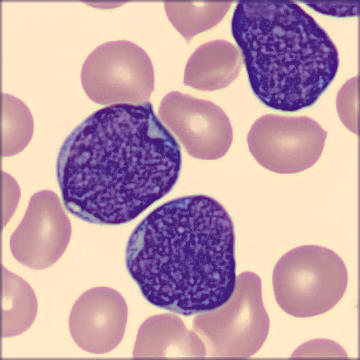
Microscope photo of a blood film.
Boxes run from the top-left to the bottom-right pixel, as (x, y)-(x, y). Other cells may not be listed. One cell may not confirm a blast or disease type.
Undifferentiated blast: (54, 101)-(183, 225)
Undifferentiated blast: (124, 192)-(238, 315)
Undifferentiated blast: (231, 0)-(345, 113)
3 cells are marked: undifferentiated blast (3).